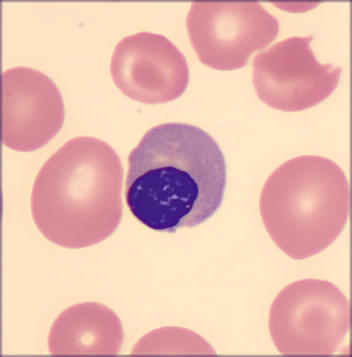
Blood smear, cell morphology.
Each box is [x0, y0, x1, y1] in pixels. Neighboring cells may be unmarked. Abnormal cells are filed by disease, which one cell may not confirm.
[125, 120, 228, 233]: erythroblast